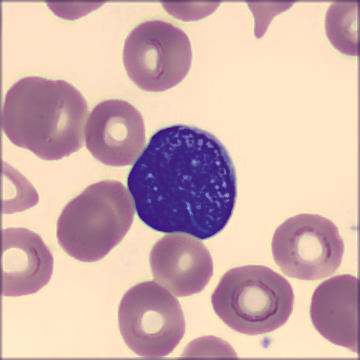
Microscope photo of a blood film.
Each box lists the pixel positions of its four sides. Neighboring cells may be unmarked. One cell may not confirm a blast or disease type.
Undifferentiated blast: left=126, top=121, right=239, bottom=241